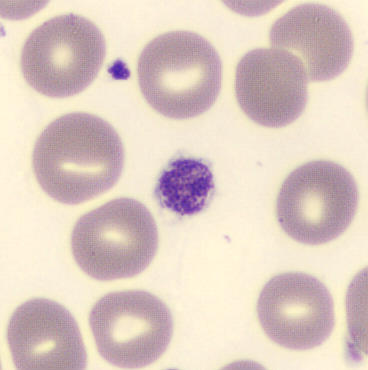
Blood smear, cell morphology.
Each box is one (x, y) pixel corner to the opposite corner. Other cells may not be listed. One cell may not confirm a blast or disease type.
Giant platelet: (132, 147) to (217, 219)